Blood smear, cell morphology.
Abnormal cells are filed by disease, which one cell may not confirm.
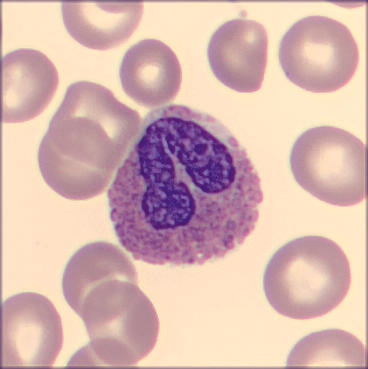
Classified as an eosinophil.